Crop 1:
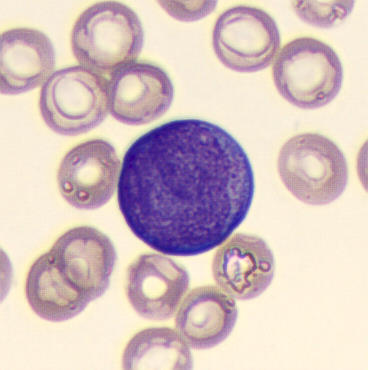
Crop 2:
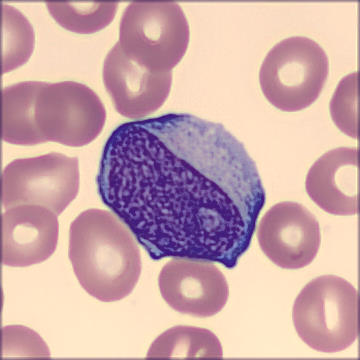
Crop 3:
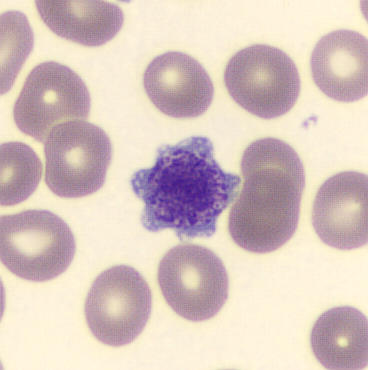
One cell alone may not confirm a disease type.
Stained blood films; one typed cell per picture, not always from one patient.
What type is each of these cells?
Crop 1: acute promyelocytic leukemia (AML-M3) cell
Crop 2: undifferentiated blast
Crop 3: giant platelet